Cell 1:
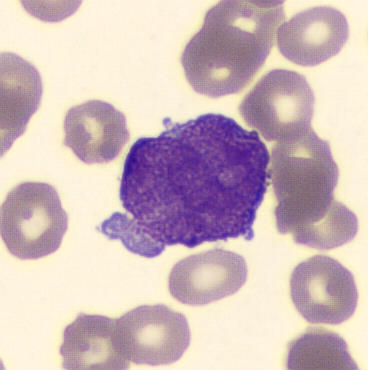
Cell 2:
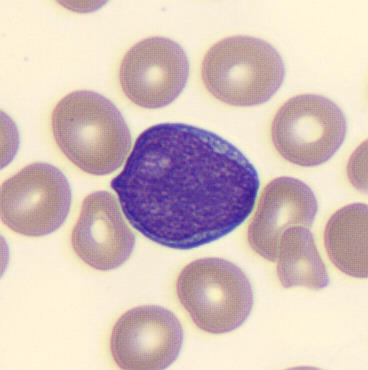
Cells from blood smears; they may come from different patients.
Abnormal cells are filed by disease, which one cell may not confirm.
Cell 1: acute promyelocytic leukemia (AML-M3) cell
Cell 2: myeloblast